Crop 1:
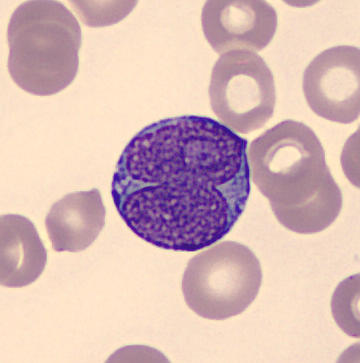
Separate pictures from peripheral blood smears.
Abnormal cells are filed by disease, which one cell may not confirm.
Myeloblast.
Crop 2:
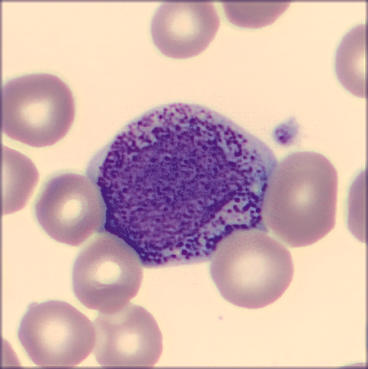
Myeloblast.